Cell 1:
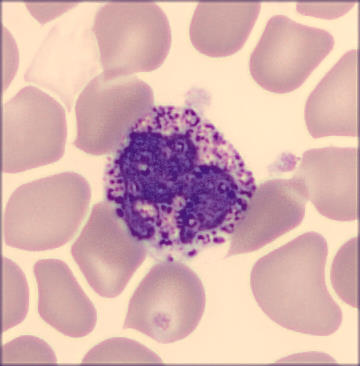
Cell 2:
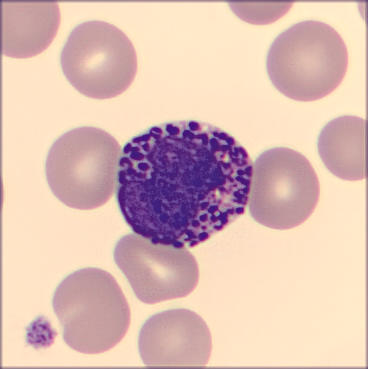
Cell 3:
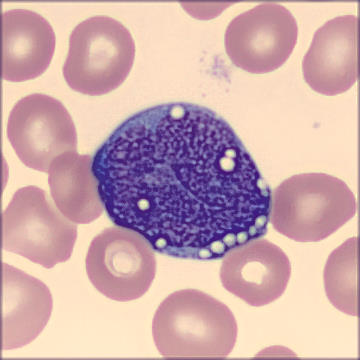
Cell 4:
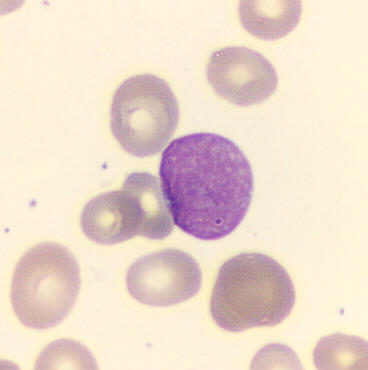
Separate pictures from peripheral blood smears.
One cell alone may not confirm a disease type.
Cell 1: basophil
Cell 2: basophil
Cell 3: undifferentiated blast
Cell 4: lymphoblast